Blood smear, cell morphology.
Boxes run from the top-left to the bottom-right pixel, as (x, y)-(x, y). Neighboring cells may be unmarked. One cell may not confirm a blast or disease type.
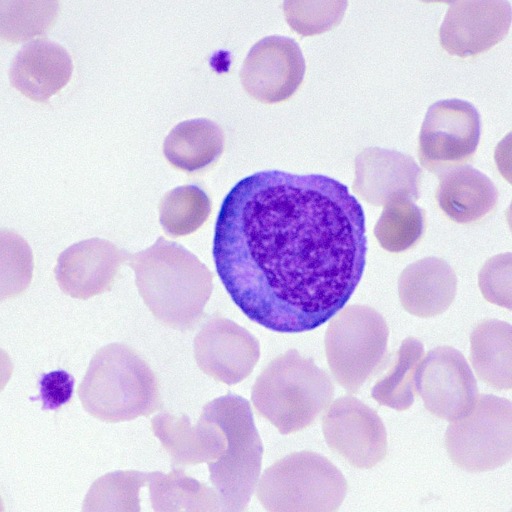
(209, 165)-(369, 332): large granular lymphocyte